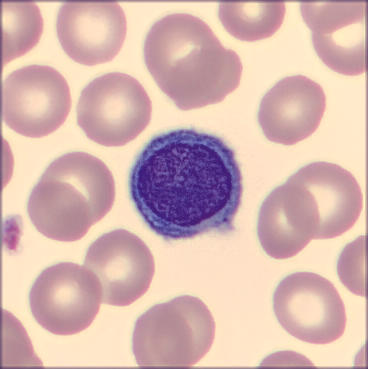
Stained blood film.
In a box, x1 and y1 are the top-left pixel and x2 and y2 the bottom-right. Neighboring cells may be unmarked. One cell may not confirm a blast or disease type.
x1=127 y1=125 x2=244 y2=240: lymphocyte